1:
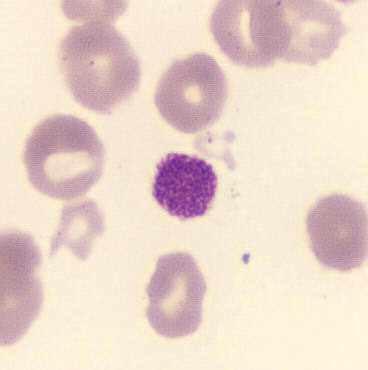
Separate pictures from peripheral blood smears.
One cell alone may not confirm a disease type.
Giant platelet.
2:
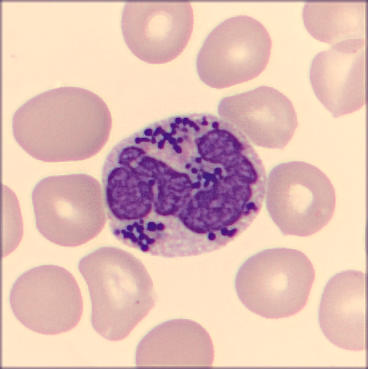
Basophil.